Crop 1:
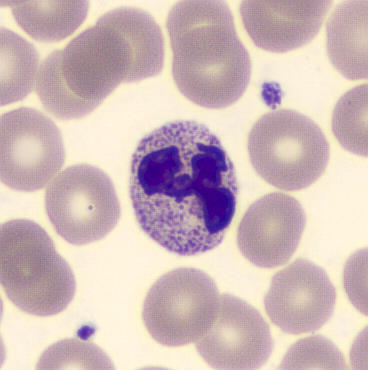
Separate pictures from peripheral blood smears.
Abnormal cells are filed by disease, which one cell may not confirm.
Neutrophil.
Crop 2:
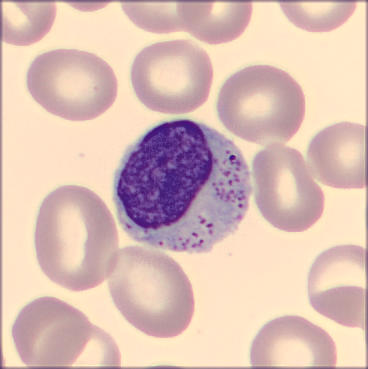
Large granular lymphocyte.
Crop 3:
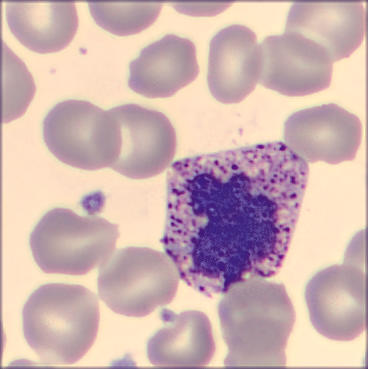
Basophil.
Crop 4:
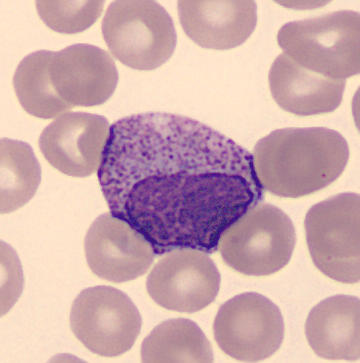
Myelocyte.
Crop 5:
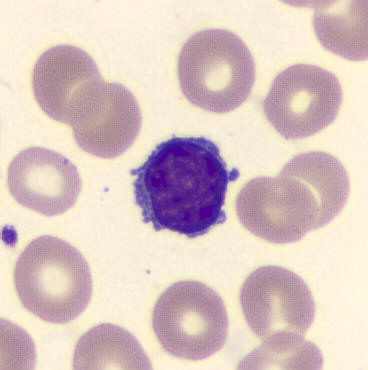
Lymphocyte.
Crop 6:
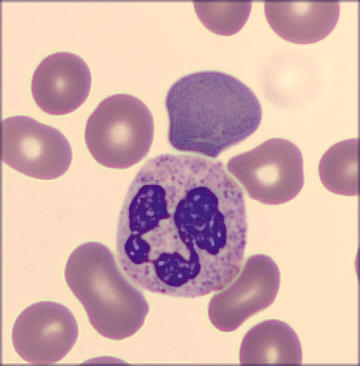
Neutrophil.
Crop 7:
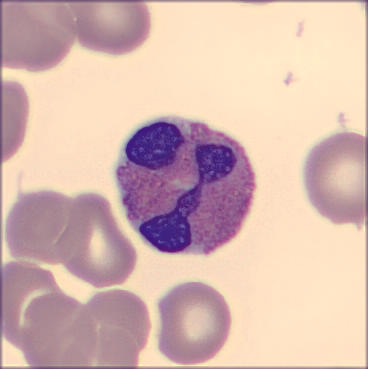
Eosinophil.
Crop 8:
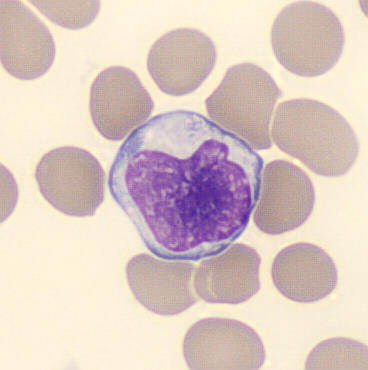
Hyperbasophilic/activated lymphocyte.